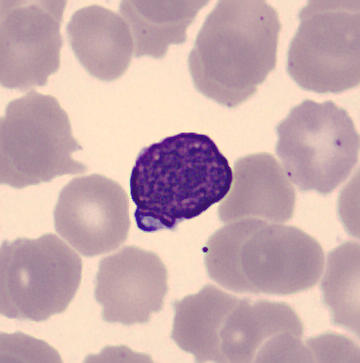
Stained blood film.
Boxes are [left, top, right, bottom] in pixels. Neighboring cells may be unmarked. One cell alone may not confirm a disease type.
Follicular lymphoma cell: [127, 130, 233, 232]